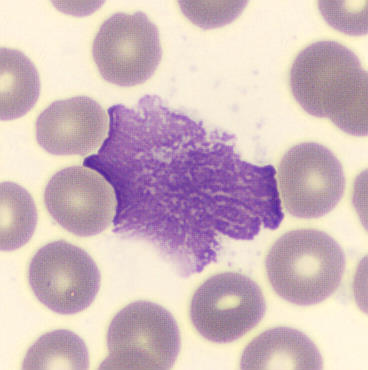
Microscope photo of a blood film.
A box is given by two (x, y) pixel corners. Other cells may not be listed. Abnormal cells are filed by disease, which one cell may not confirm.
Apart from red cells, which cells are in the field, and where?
Lysed cell: (82, 93)-(285, 279)